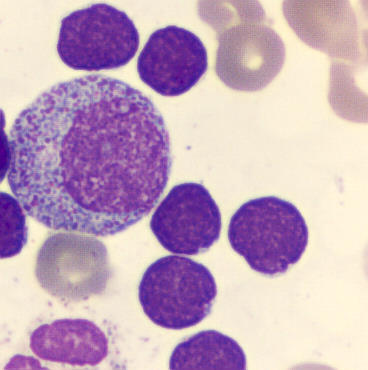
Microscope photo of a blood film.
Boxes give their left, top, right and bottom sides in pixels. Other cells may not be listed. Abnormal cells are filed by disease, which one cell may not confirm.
Promyelocyte: left=5, top=55, right=167, bottom=229
Lysed cell: left=8, top=308, right=124, bottom=370
Follicular lymphoma cell: left=54, top=1, right=139, bottom=72
Follicular lymphoma cell: left=135, top=254, right=220, bottom=331
Follicular lymphoma cell: left=137, top=24, right=209, bottom=96
Follicular lymphoma cell: left=149, top=179, right=224, bottom=257
Follicular lymphoma cell: left=225, top=193, right=312, bottom=276
7 cells are marked: follicular lymphoma cell (5), promyelocyte (1) and lysed cell (1).